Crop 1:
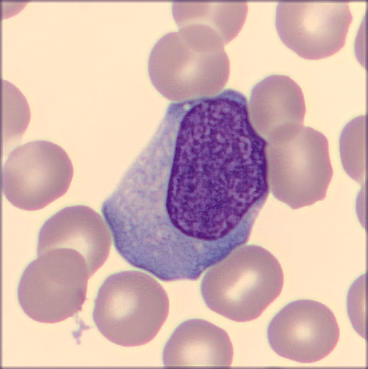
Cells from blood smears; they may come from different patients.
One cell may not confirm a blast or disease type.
Hyperbasophilic/activated lymphocyte.
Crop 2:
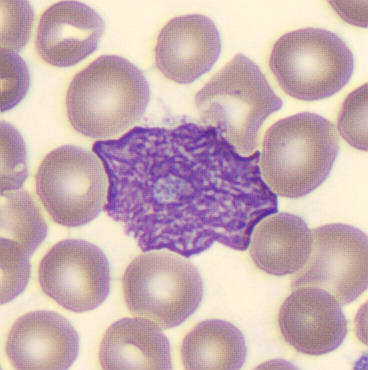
Lysed cell.
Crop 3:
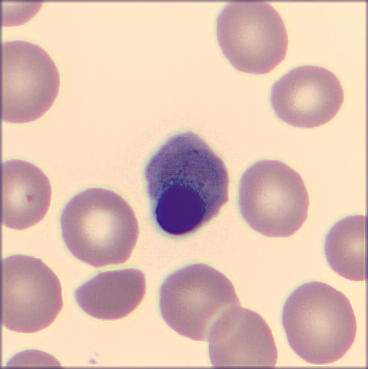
Erythroblast.
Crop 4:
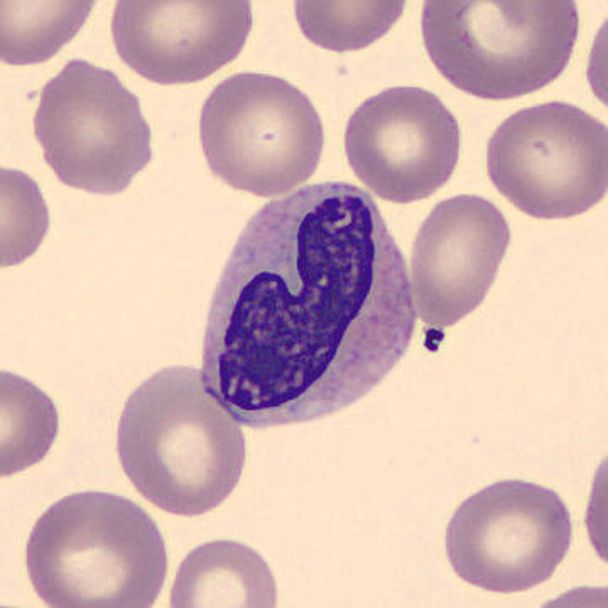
Metamyelocyte.
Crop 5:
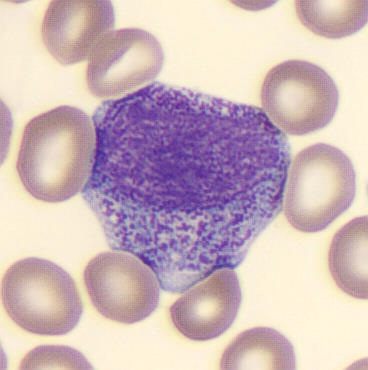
Promyelocyte.
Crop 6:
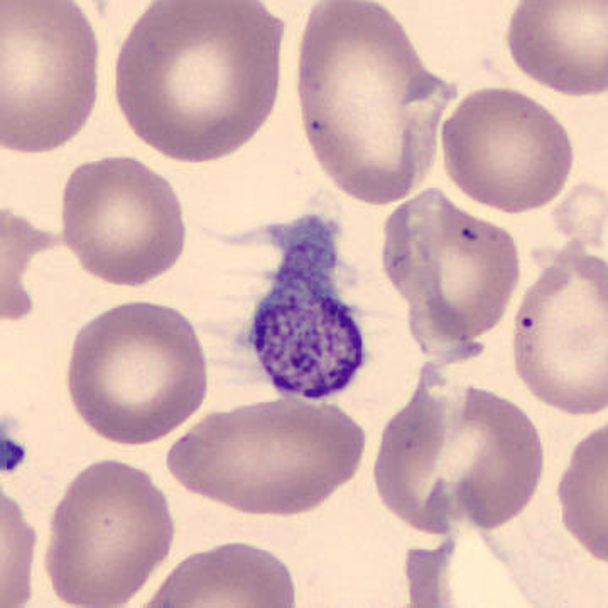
Giant platelet.
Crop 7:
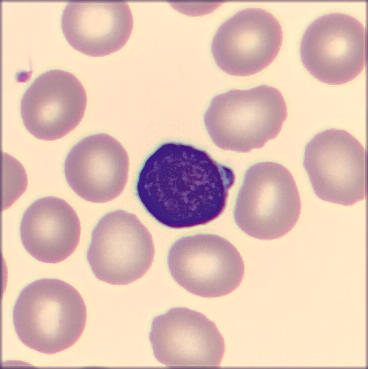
Lymphoblast.
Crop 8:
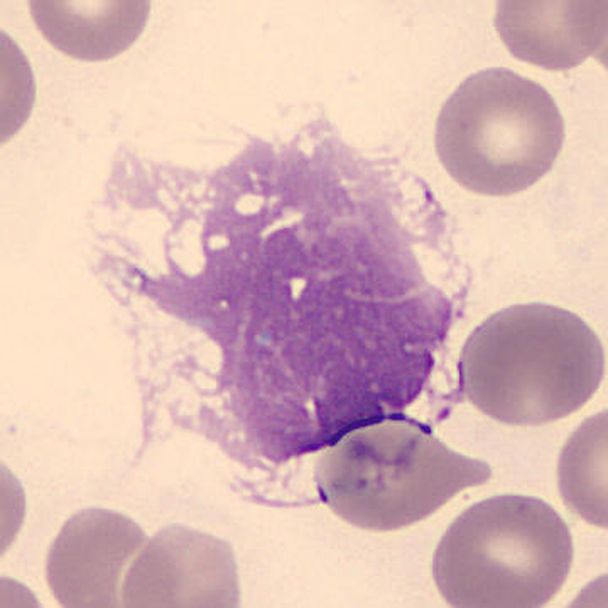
Lysed cell.